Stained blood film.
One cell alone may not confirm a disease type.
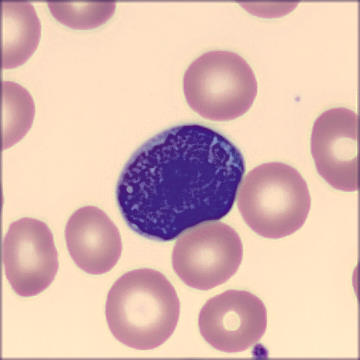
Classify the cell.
Undifferentiated blast.